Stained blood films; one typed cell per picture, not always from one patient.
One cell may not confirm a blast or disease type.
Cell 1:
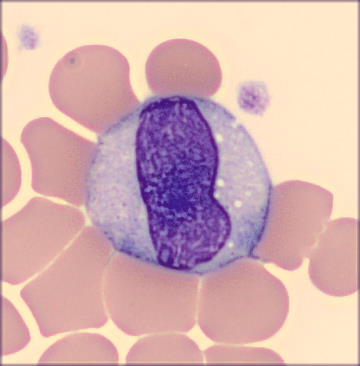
Monocyte.
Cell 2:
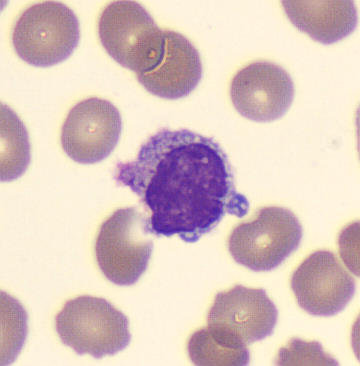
Lymphocyte.
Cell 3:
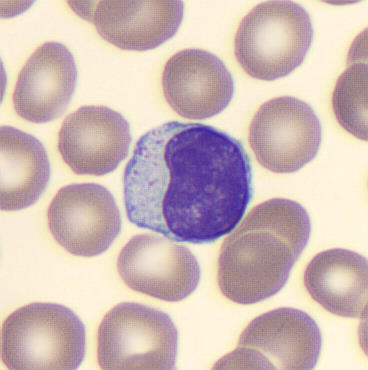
Large granular lymphocyte.
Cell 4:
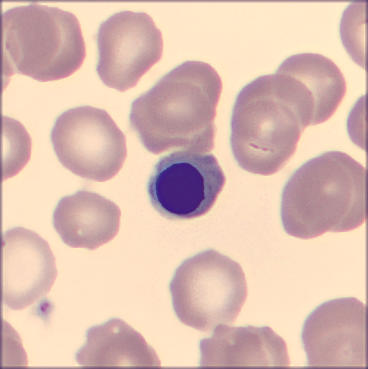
Erythroblast.